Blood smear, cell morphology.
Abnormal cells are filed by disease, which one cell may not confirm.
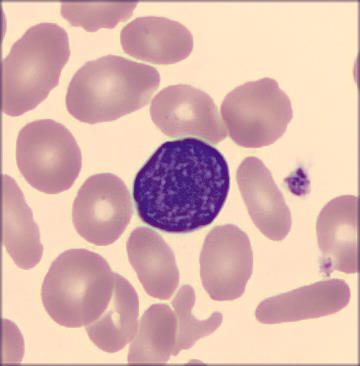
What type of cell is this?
The cell is a lymphoblast.